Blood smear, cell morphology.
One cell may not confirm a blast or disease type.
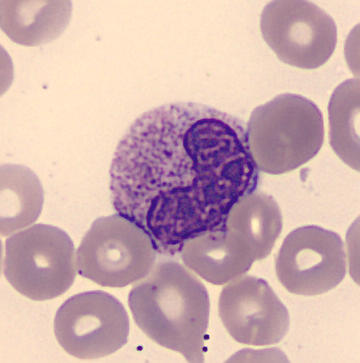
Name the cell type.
Metamyelocyte.